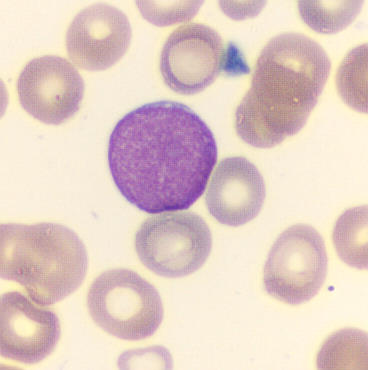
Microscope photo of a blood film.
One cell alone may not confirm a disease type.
This is a lymphoblast.